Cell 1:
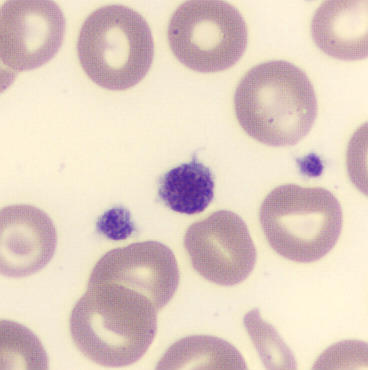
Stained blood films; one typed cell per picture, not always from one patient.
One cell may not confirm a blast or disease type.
Giant platelet.
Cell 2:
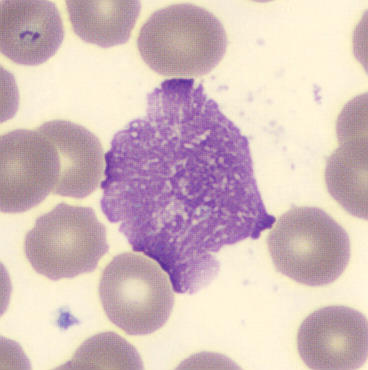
Lysed cell.
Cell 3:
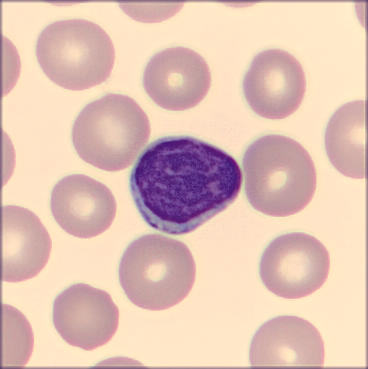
Chronic lymphocytic leukemia cell.
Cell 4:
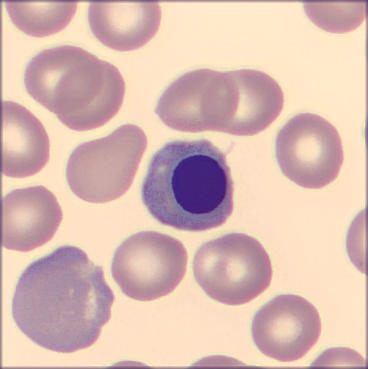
Erythroblast.
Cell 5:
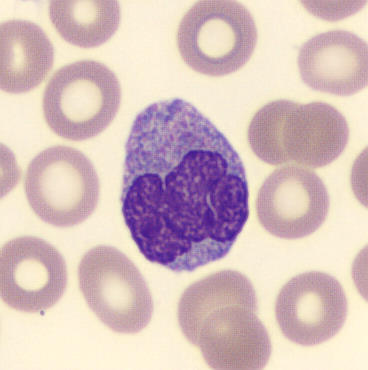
Monocyte.
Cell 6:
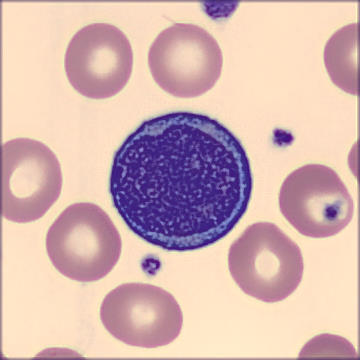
Myeloblast.